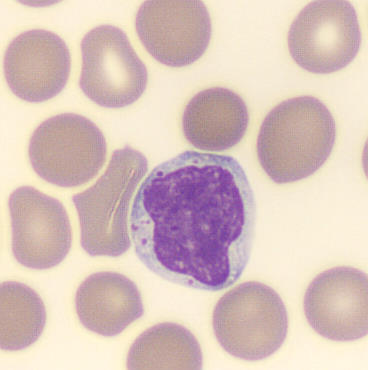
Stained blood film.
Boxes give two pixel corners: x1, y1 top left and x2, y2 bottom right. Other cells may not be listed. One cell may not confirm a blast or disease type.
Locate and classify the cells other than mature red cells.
Large granular lymphocyte: x1=126 y1=146 x2=259 y2=293